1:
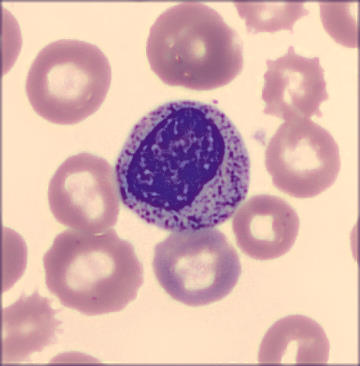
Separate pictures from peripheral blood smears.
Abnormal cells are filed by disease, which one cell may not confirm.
Myelocyte.
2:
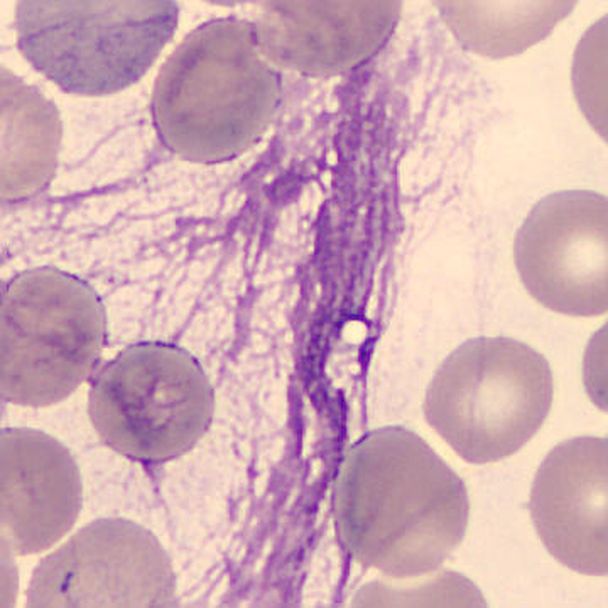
Lysed cell.